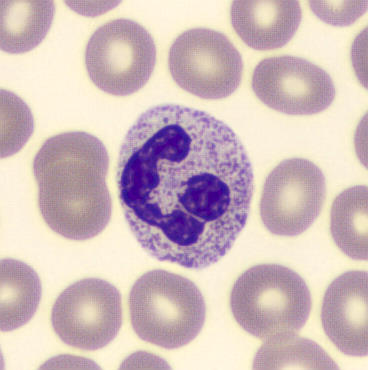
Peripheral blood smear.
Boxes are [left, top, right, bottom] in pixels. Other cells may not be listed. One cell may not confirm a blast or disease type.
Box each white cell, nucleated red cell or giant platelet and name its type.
Neutrophil: [113, 103, 257, 271]